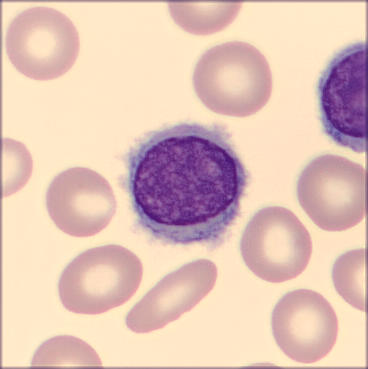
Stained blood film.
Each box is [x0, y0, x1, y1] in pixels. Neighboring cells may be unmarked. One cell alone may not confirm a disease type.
Marginal zone lymphoma cell: [124, 119, 249, 249]